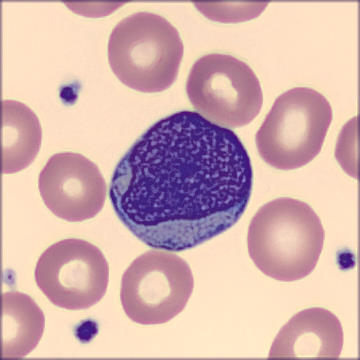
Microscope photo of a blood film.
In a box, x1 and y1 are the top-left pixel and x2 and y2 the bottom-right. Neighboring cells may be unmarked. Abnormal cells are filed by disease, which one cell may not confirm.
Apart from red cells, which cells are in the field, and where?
Myeloblast: x1=108 y1=109 x2=255 y2=253